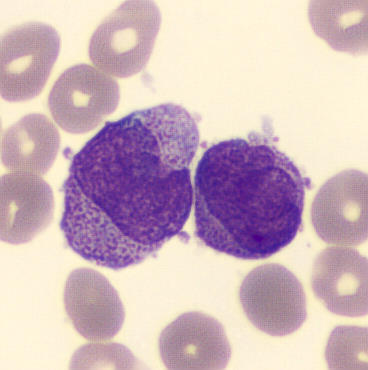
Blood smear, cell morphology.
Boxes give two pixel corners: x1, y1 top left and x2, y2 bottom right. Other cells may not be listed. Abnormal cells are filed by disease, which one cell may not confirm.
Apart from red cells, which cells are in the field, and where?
Acute promyelocytic leukemia (AML-M3) cell: x1=57 y1=105 x2=200 y2=270
Acute promyelocytic leukemia (AML-M3) cell: x1=191 y1=129 x2=309 y2=260